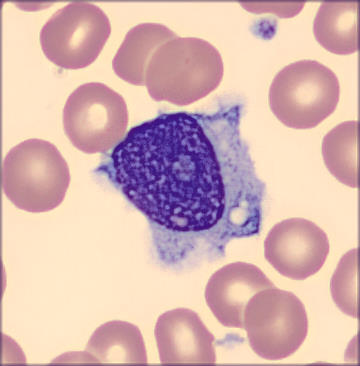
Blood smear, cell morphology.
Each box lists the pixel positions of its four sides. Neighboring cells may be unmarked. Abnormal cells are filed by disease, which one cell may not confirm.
Marginal zone lymphoma cell: left=94, top=99, right=267, bottom=276